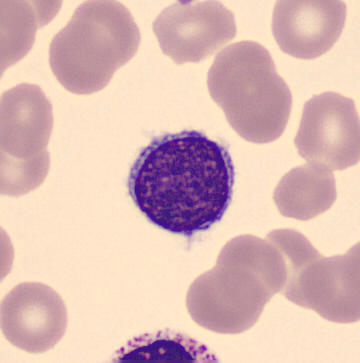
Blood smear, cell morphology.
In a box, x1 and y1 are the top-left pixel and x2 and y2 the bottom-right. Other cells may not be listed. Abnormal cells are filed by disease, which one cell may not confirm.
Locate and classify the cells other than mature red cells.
Marginal zone lymphoma cell: x1=125 y1=127 x2=236 y2=237